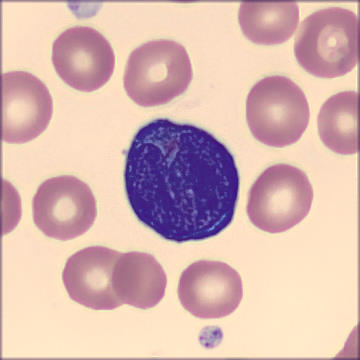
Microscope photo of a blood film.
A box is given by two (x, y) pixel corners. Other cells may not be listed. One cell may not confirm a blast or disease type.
(122, 115)-(241, 244): acute promyelocytic leukemia (AML-M3) cell